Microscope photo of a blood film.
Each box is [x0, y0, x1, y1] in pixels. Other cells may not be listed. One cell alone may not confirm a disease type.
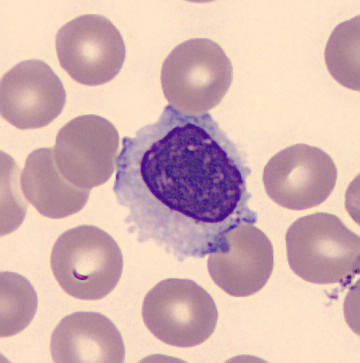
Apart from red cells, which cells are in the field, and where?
Large granular lymphocyte: [112, 104, 254, 260]